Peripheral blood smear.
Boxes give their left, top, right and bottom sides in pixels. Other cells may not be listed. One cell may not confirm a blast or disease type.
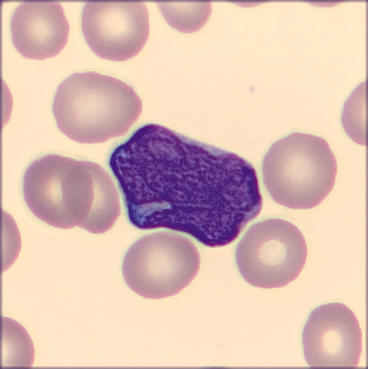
Lymphoblast: left=107, top=120, right=260, bottom=247